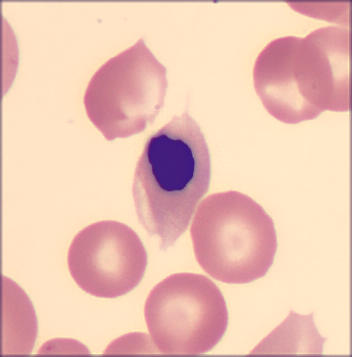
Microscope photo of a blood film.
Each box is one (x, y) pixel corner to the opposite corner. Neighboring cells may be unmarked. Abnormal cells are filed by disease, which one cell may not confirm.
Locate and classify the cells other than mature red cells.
Erythroblast: (130, 113) to (211, 248)